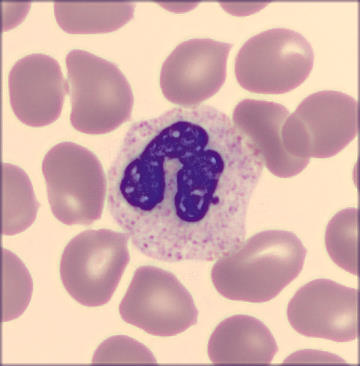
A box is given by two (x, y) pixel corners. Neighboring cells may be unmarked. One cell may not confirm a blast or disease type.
Stained blood film.
(105, 105)-(260, 261): neutrophil